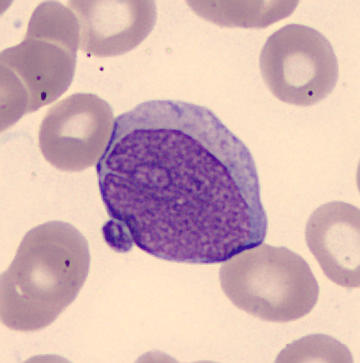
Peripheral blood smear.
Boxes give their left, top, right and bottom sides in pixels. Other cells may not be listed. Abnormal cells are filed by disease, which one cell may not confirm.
left=93, top=98, right=267, bottom=266: mantle cell lymphoma cell